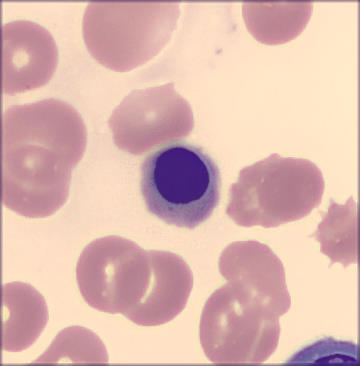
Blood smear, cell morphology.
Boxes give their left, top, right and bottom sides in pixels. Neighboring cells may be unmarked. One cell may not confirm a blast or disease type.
left=138, top=141, right=223, bottom=228: erythroblast